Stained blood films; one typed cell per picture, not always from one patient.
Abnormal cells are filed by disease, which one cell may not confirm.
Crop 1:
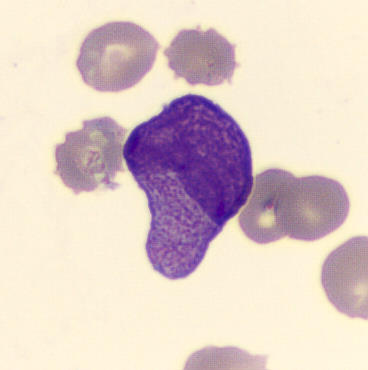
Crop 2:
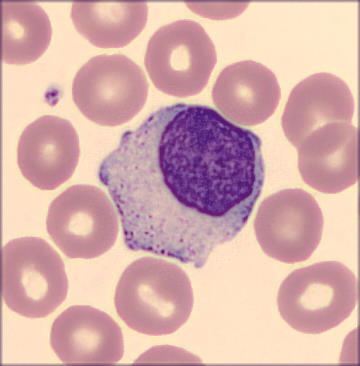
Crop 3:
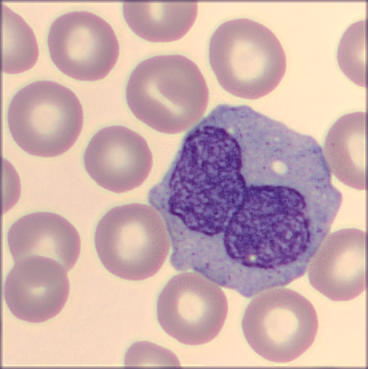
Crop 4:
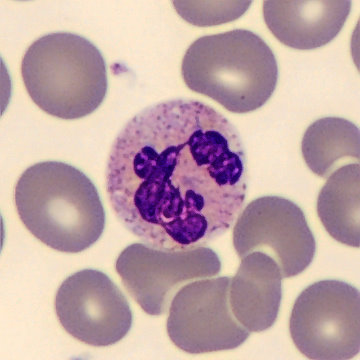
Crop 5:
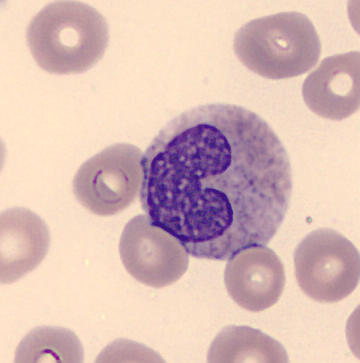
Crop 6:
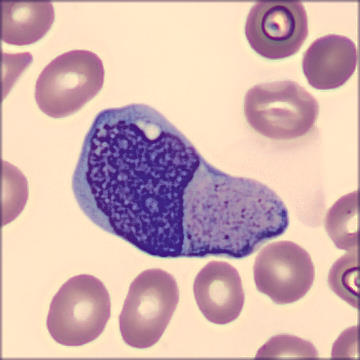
Crop 1: acute promyelocytic leukemia (AML-M3) cell
Crop 2: large granular lymphocyte
Crop 3: monocyte
Crop 4: neutrophil
Crop 5: metamyelocyte
Crop 6: acute promyelocytic leukemia (AML-M3) cell